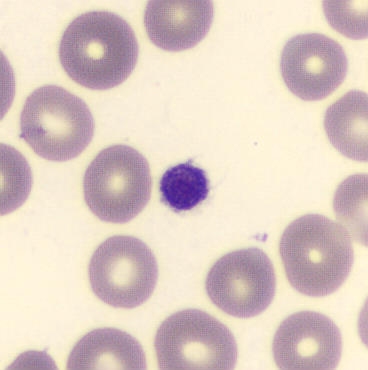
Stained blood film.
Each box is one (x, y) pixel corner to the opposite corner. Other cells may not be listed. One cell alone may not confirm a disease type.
Giant platelet: (156, 159) to (212, 215)